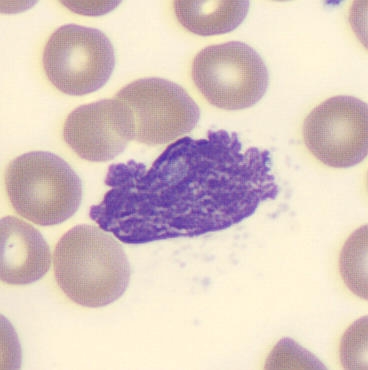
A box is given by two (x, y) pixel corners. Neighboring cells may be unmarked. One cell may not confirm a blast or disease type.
Blood smear, cell morphology.
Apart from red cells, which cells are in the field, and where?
Lysed cell: (87, 125)-(278, 252)